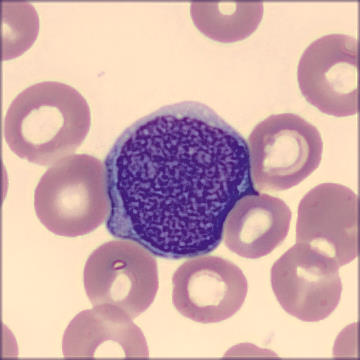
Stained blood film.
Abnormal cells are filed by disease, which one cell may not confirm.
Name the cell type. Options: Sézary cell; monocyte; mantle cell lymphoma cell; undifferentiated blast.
Undifferentiated blast.